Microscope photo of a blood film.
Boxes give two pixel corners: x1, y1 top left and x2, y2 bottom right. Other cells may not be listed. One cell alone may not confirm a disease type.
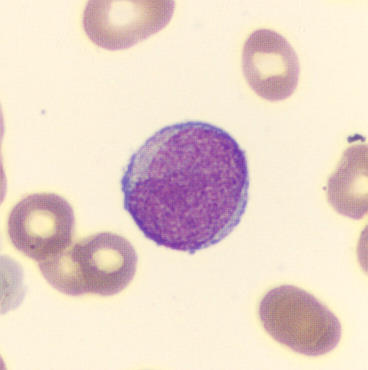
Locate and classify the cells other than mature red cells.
Acute promyelocytic leukemia (AML-M3) cell: x1=118 y1=117 x2=255 y2=257